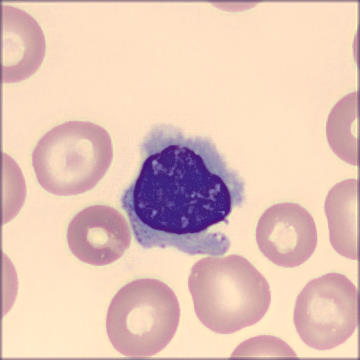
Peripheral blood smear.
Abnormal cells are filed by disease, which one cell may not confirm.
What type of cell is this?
The cell is a large granular lymphocyte.